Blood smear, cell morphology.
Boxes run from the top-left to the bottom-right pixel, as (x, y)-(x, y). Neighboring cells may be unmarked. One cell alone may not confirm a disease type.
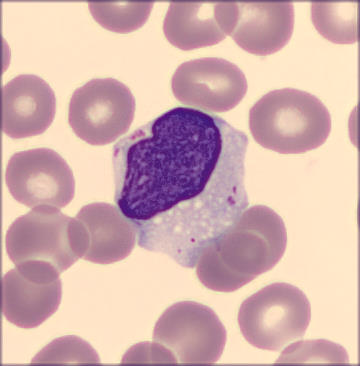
Large granular lymphocyte: (110, 105)-(248, 268)